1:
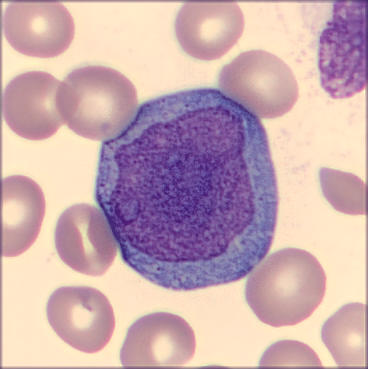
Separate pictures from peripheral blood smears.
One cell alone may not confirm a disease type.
Monoblast.
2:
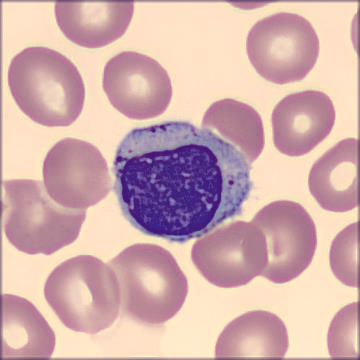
Large granular lymphocyte.